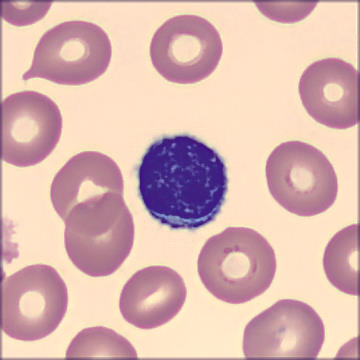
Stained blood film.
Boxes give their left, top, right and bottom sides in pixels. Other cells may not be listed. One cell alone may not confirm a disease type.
Chronic lymphocytic leukemia cell: left=136, top=131, right=229, bottom=232